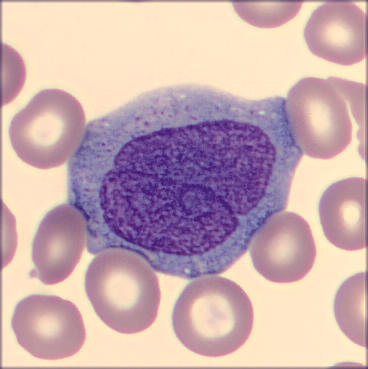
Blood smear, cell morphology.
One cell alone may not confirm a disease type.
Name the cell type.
Monoblast.